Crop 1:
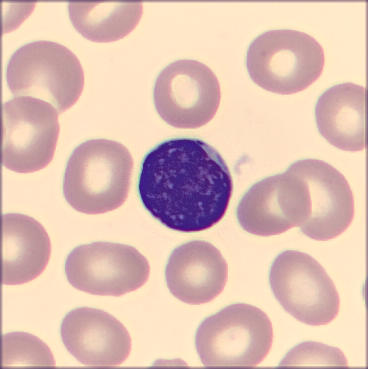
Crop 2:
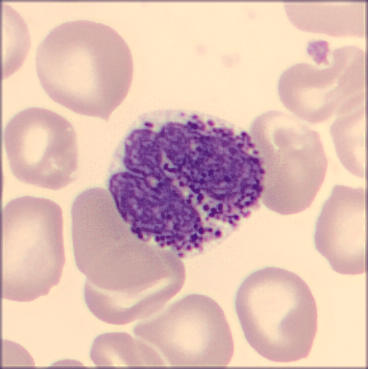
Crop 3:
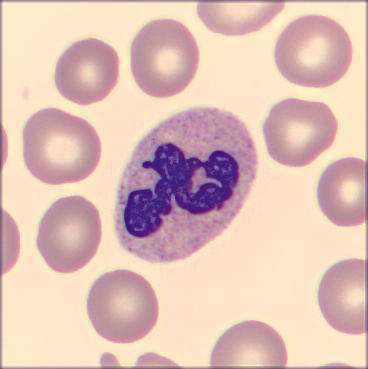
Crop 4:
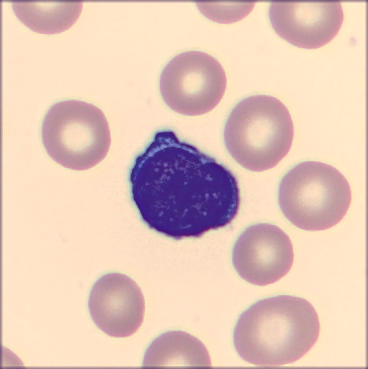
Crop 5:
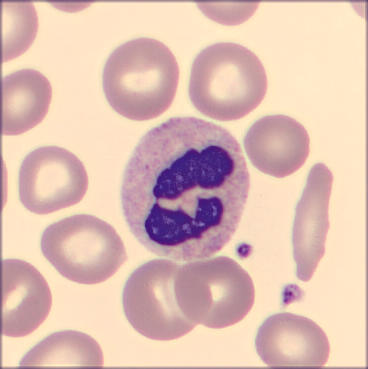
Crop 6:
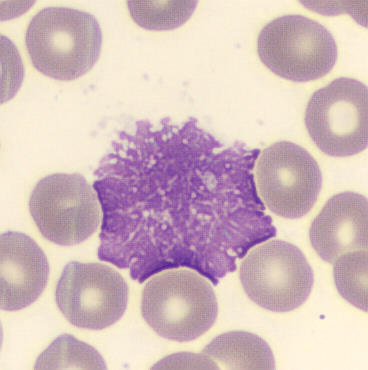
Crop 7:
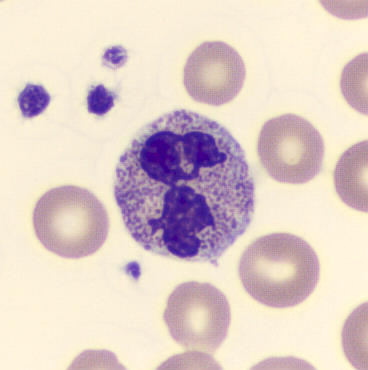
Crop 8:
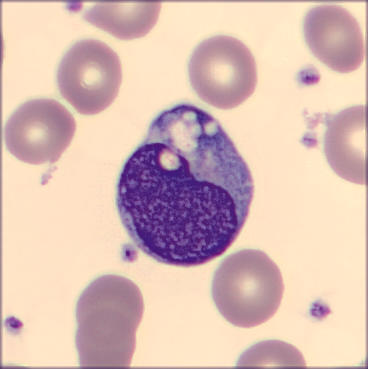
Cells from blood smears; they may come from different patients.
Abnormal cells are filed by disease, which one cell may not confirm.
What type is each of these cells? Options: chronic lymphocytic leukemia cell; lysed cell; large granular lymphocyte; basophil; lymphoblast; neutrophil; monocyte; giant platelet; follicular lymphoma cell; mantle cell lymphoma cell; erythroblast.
Crop 1: chronic lymphocytic leukemia cell
Crop 2: basophil
Crop 3: neutrophil
Crop 4: lymphoblast
Crop 5: neutrophil
Crop 6: lysed cell
Crop 7: neutrophil
Crop 8: monocyte